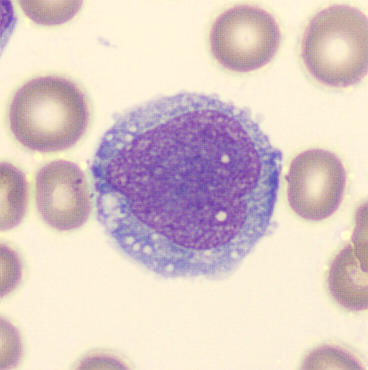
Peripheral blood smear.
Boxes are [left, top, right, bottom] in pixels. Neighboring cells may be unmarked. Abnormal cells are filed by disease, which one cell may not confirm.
Monoblast: [87, 86, 286, 284]